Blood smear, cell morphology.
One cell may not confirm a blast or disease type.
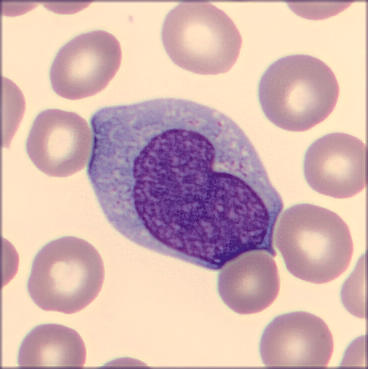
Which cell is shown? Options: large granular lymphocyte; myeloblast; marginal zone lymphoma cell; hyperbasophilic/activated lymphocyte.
Hyperbasophilic/activated lymphocyte.